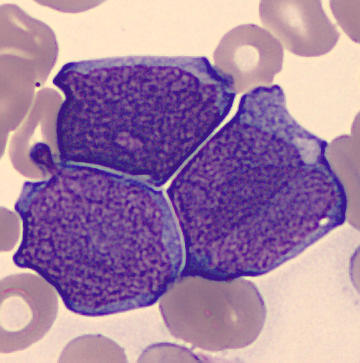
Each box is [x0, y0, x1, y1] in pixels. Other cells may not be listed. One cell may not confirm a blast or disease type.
Microscope photo of a blood film.
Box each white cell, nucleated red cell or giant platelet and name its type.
Myeloblast: [1, 127, 174, 309]
Myeloblast: [34, 42, 231, 181]
Myeloblast: [167, 81, 351, 276]
3 cells are marked: myeloblast (3).